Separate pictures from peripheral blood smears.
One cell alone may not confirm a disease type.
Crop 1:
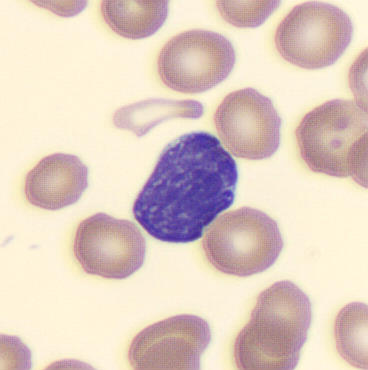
Lymphoblast.
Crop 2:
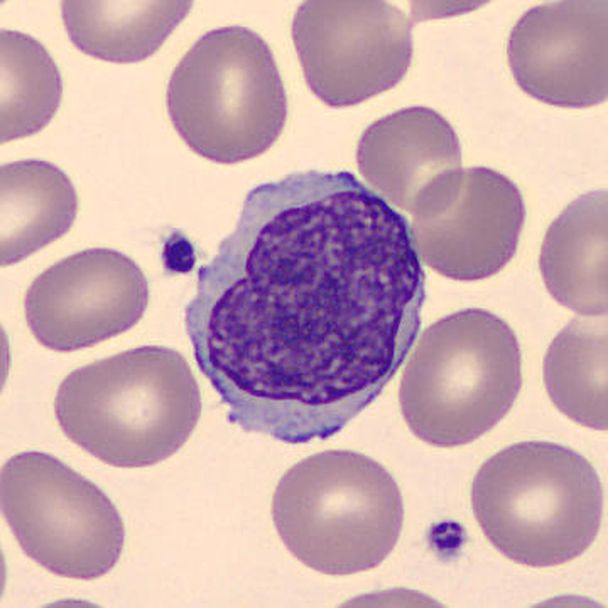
Marginal zone lymphoma cell.